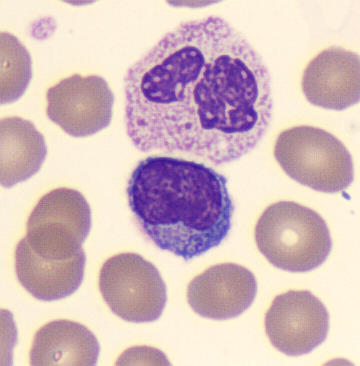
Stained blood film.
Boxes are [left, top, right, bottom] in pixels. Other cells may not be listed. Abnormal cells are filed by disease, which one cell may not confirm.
Neutrophil: [117, 46, 269, 155]
Lymphocyte: [123, 151, 236, 261]